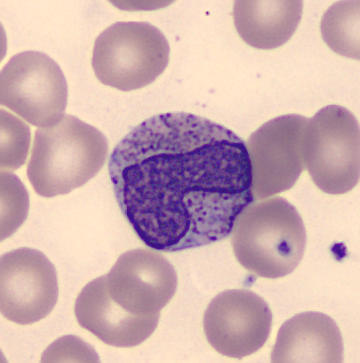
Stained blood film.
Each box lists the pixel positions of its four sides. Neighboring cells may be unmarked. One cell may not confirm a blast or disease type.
Metamyelocyte: left=107, top=110, right=254, bottom=255